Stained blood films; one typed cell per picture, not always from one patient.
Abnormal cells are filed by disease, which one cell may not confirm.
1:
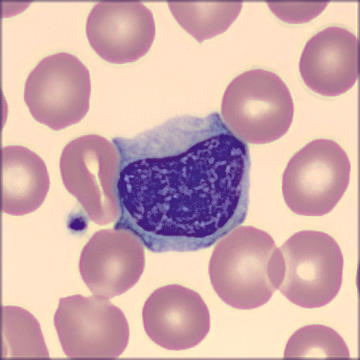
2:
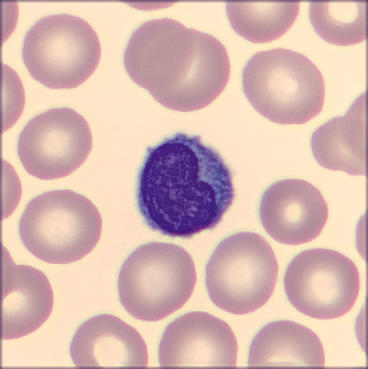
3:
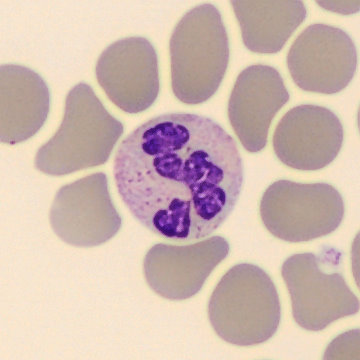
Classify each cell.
1: chronic lymphocytic leukemia cell
2: lymphocyte
3: neutrophil